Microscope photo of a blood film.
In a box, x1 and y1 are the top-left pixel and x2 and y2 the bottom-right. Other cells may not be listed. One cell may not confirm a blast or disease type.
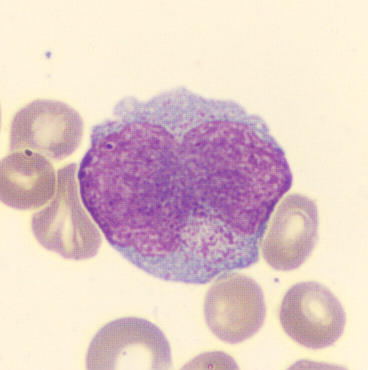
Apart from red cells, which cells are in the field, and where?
Acute promyelocytic leukemia (AML-M3) cell: x1=76 y1=84 x2=292 y2=289